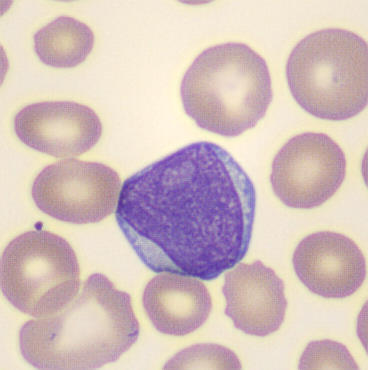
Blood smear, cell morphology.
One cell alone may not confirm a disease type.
This is an undifferentiated blast.